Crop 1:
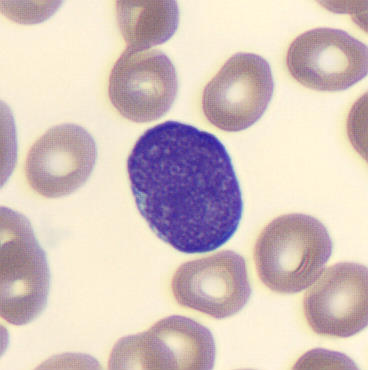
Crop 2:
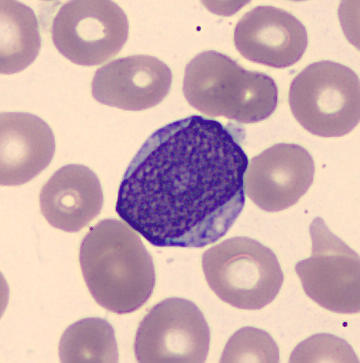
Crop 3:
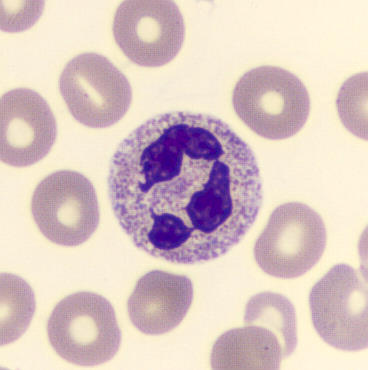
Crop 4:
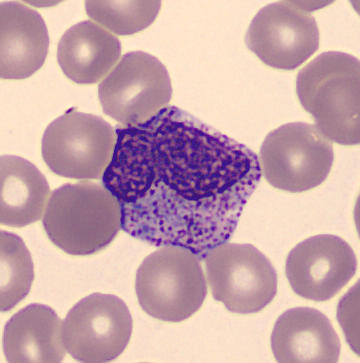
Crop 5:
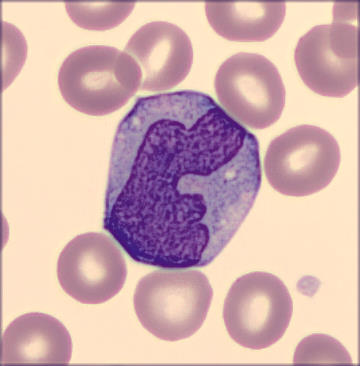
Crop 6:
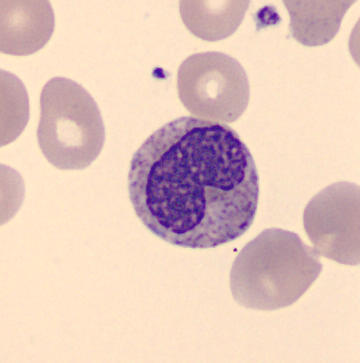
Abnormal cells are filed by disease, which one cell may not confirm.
Separate pictures from peripheral blood smears.
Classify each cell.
Crop 1: undifferentiated blast
Crop 2: undifferentiated blast
Crop 3: neutrophil
Crop 4: metamyelocyte
Crop 5: monocyte
Crop 6: metamyelocyte